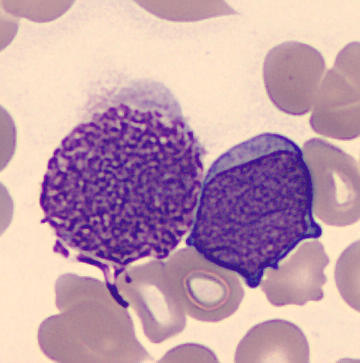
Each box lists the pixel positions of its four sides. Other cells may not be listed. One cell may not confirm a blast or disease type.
Peripheral blood smear.
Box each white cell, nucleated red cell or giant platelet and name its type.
Myeloblast: left=38, top=76, right=204, bottom=269
Myeloblast: left=191, top=133, right=315, bottom=285